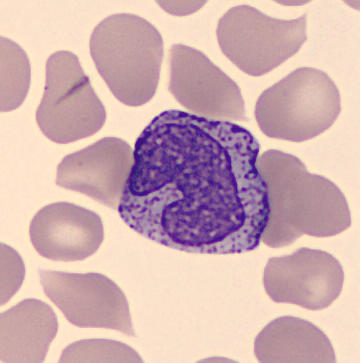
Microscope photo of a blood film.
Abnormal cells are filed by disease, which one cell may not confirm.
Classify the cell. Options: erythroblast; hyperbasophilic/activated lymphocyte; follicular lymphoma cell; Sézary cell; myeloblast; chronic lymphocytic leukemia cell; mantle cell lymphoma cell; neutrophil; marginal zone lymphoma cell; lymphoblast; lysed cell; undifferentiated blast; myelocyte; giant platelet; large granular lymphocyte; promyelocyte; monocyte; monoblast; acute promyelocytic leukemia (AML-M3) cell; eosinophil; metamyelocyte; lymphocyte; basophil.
This is a metamyelocyte.